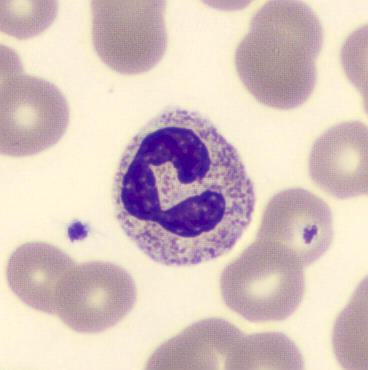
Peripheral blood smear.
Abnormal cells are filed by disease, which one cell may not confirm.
Classified as a neutrophil.